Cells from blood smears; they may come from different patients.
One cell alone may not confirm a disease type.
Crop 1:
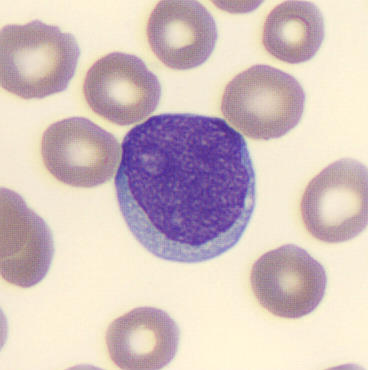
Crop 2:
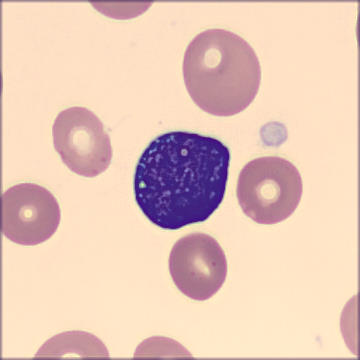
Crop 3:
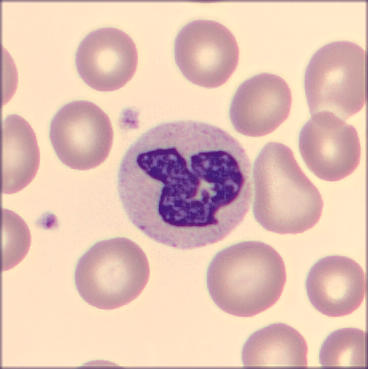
Crop 1: myeloblast
Crop 2: lymphoblast
Crop 3: neutrophil